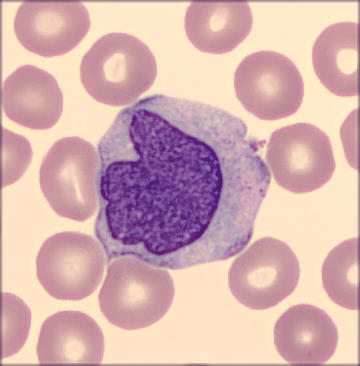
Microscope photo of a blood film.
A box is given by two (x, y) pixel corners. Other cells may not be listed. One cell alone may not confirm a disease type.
Monocyte: (92, 92)-(270, 271)